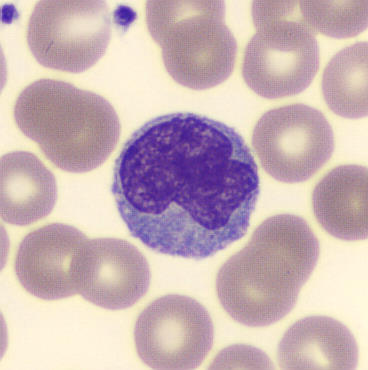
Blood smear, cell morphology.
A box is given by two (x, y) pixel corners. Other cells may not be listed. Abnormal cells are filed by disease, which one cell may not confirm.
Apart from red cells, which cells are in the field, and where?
Monocyte: (109, 107)-(262, 259)